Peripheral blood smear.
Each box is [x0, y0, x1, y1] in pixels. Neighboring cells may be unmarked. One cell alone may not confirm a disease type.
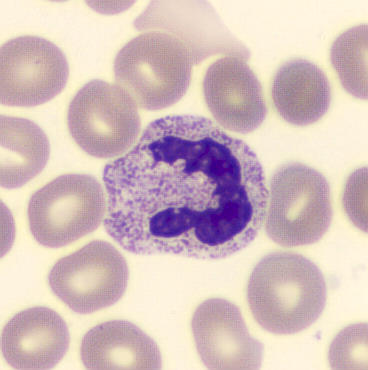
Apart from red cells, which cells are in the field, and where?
Neutrophil: [100, 113, 270, 262]